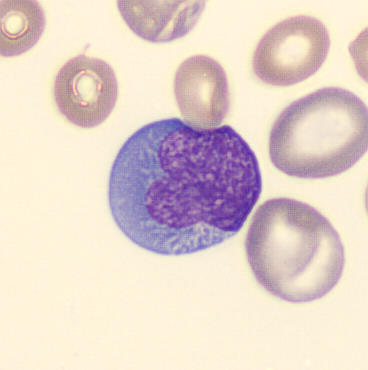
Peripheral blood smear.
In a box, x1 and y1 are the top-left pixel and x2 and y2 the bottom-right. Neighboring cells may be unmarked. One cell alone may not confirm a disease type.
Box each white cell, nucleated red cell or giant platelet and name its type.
Hyperbasophilic/activated lymphocyte: x1=105 y1=114 x2=264 y2=259